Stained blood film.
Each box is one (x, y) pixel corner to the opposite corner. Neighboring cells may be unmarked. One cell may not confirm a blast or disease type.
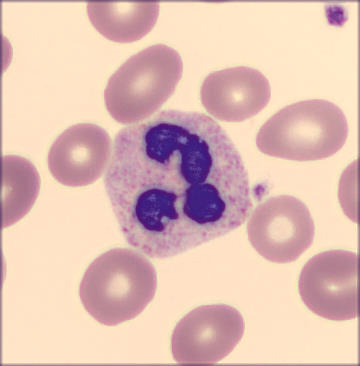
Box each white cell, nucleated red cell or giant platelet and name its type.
Neutrophil: (101, 108) to (250, 259)